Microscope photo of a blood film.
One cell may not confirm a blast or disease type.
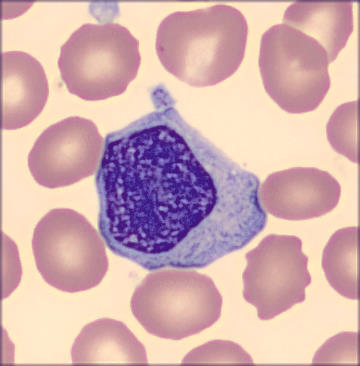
Follicular lymphoma cell.